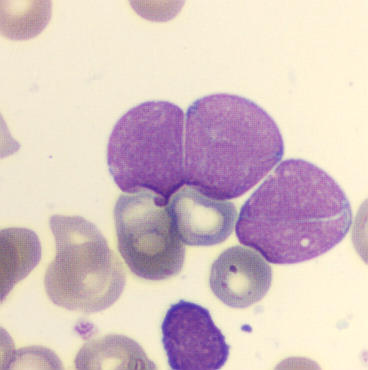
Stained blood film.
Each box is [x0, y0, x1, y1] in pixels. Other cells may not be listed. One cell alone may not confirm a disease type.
Lymphoblast: [70, 91, 171, 199]
Lymphoblast: [180, 79, 274, 187]
Lymphoblast: [236, 157, 352, 266]
3 cells are marked: lymphoblast (3).